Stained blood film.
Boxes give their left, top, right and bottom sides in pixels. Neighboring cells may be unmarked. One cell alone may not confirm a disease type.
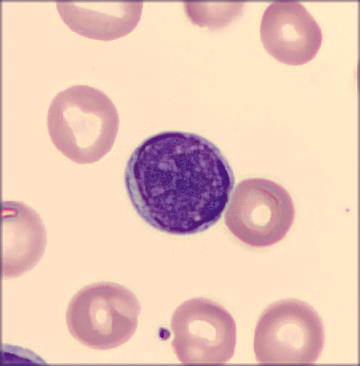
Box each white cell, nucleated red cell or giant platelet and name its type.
Chronic lymphocytic leukemia cell: left=0, top=342, right=62, bottom=365
Chronic lymphocytic leukemia cell: left=123, top=128, right=235, bottom=237